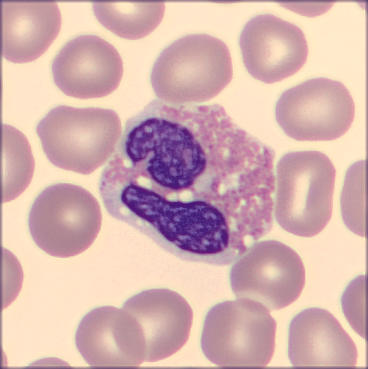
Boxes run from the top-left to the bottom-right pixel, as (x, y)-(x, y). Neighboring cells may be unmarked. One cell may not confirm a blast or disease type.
Peripheral blood smear.
Eosinophil: (98, 96)-(276, 268)